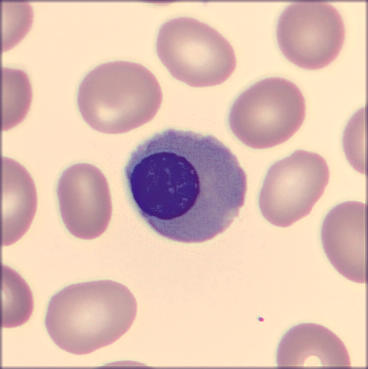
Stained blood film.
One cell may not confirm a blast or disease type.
Cell type: erythroblast.